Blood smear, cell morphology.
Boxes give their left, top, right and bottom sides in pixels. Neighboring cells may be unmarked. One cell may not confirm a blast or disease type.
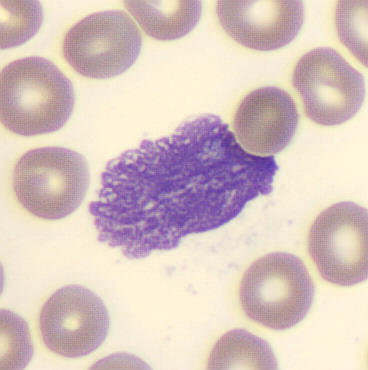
left=86, top=112, right=279, bottom=263: lysed cell